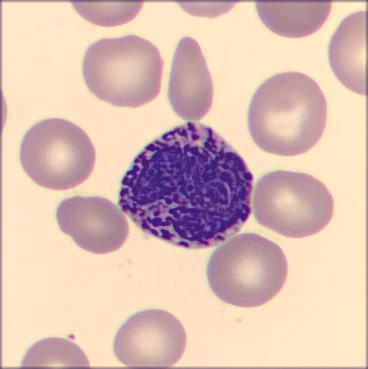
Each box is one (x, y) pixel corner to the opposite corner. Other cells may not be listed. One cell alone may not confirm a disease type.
Stained blood film.
Basophil: (116, 120) to (256, 251)